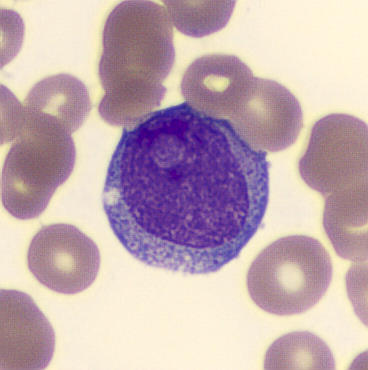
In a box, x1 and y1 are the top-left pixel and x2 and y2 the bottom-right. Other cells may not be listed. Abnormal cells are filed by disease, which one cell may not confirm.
Microscope photo of a blood film.
Monoblast: x1=98 y1=101 x2=272 y2=278